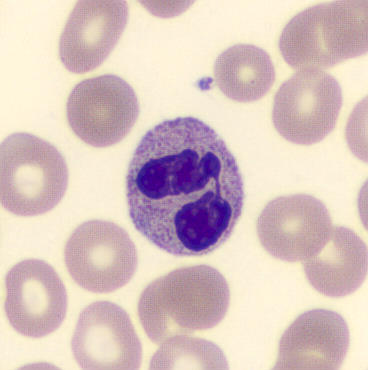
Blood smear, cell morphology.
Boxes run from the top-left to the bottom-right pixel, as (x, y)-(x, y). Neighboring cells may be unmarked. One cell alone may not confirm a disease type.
Neutrophil: (124, 115)-(247, 259)